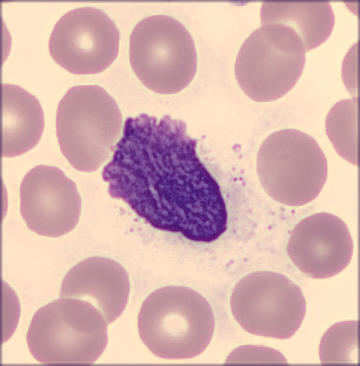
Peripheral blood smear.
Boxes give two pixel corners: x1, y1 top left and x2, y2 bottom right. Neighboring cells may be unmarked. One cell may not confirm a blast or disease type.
Lysed cell: x1=102 y1=110 x2=227 y2=246